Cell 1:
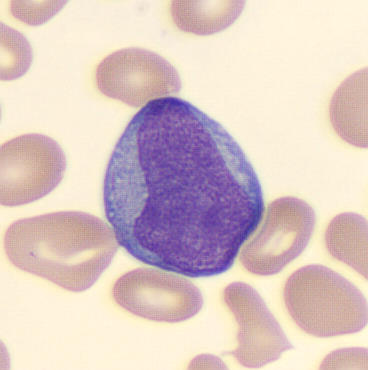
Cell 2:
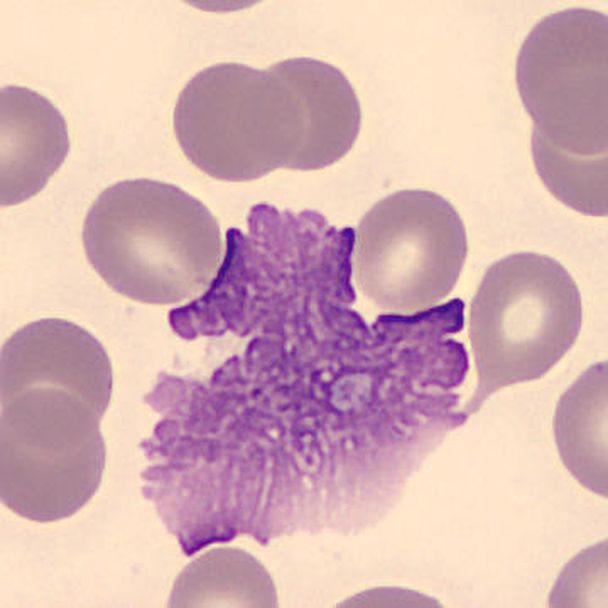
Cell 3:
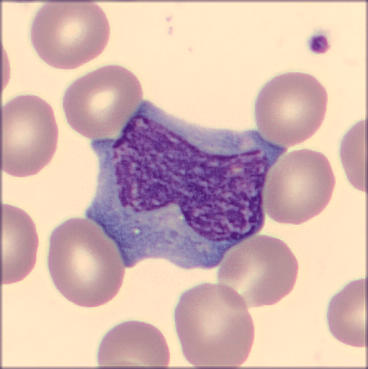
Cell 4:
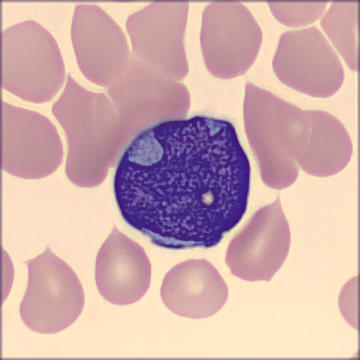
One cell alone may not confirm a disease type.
Cells from blood smears; they may come from different patients.
Cell 1: myeloblast
Cell 2: lysed cell
Cell 3: hyperbasophilic/activated lymphocyte
Cell 4: myeloblast